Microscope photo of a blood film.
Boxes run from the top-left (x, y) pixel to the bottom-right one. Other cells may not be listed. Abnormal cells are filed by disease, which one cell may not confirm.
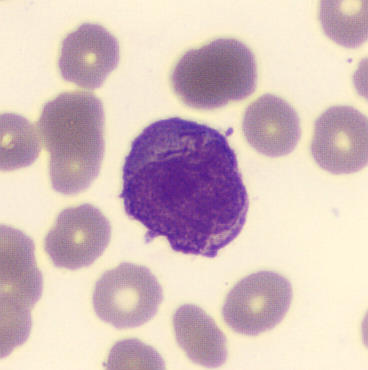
Acute promyelocytic leukemia (AML-M3) cell: (118, 115) to (252, 260)